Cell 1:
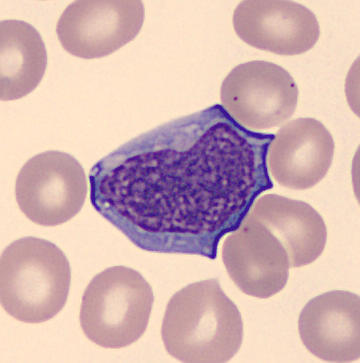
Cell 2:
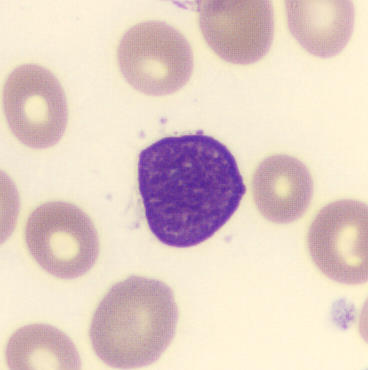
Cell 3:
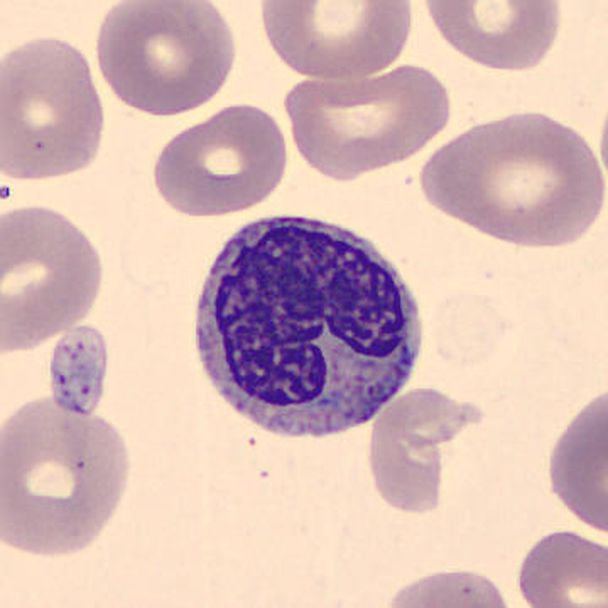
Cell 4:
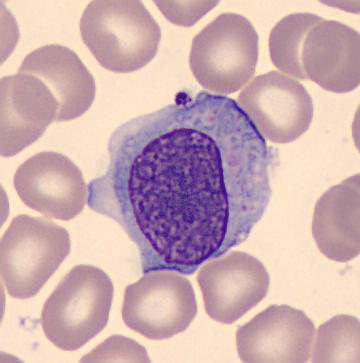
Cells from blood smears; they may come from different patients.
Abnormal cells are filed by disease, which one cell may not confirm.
Cell 1: hyperbasophilic/activated lymphocyte
Cell 2: lysed cell
Cell 3: metamyelocyte
Cell 4: hyperbasophilic/activated lymphocyte